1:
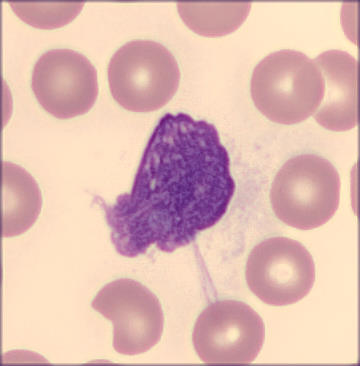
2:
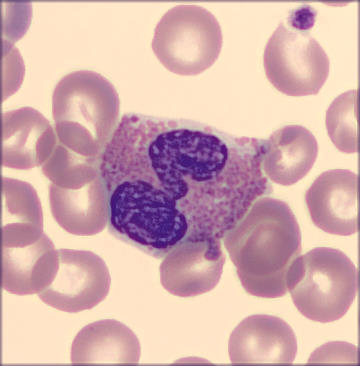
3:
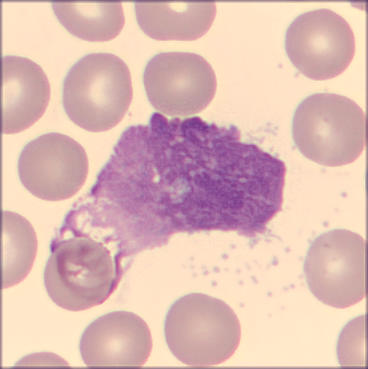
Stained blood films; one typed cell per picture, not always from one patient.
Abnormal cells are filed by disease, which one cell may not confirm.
1: lysed cell
2: eosinophil
3: lysed cell